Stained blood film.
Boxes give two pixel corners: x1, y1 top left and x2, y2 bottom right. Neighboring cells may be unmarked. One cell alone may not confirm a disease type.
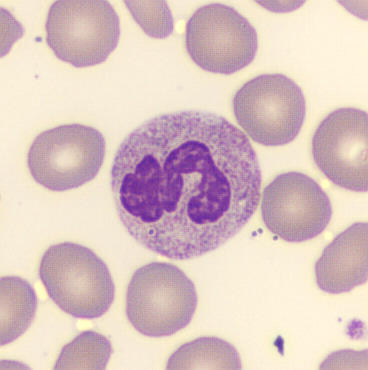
Neutrophil: x1=109 y1=105 x2=263 y2=260